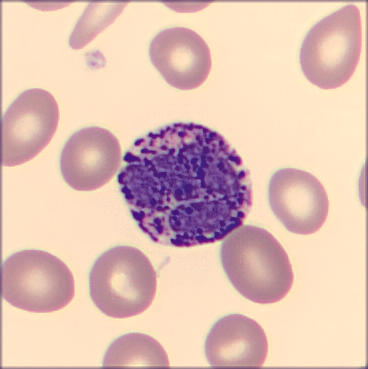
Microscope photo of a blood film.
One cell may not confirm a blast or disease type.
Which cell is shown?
The cell is a basophil.